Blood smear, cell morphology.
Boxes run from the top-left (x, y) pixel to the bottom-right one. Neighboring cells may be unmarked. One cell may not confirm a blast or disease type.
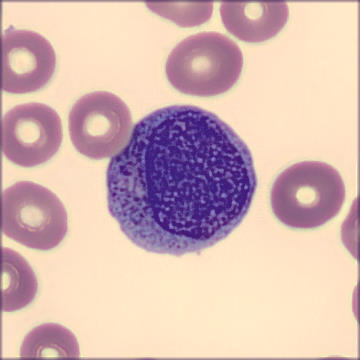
Acute promyelocytic leukemia (AML-M3) cell: (104, 104) to (258, 257)